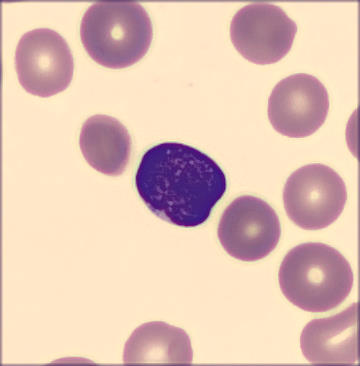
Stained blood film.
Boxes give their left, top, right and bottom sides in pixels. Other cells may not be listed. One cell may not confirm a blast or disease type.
left=133, top=139, right=227, bottom=227: follicular lymphoma cell